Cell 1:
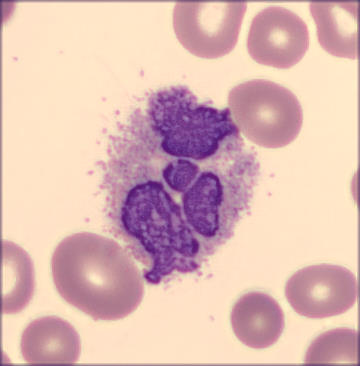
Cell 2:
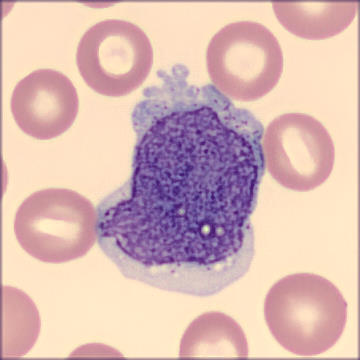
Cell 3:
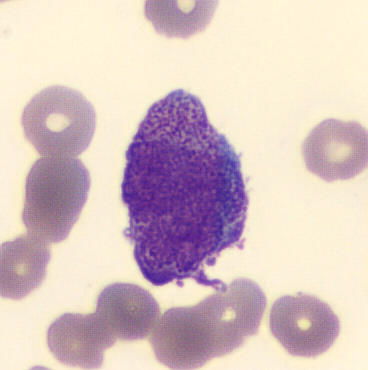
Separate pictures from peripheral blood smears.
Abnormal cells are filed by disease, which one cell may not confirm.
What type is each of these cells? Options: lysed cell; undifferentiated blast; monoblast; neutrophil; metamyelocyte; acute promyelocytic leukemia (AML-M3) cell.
Cell 1: lysed cell
Cell 2: monoblast
Cell 3: acute promyelocytic leukemia (AML-M3) cell